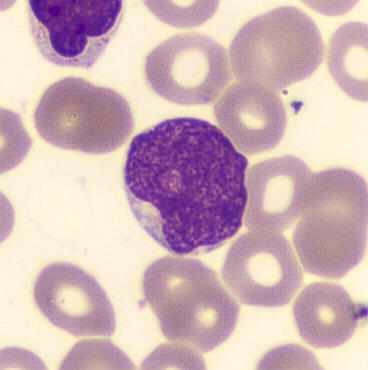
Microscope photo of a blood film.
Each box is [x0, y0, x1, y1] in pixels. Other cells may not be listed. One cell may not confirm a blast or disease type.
Myeloblast: [121, 115, 250, 256]